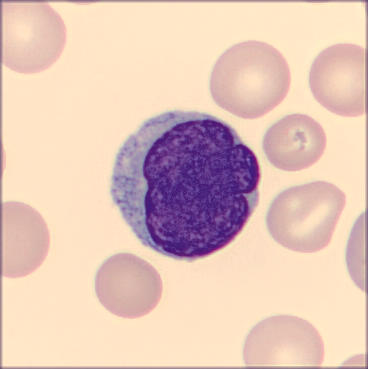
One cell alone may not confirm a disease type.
Microscope photo of a blood film.
Sézary cell.